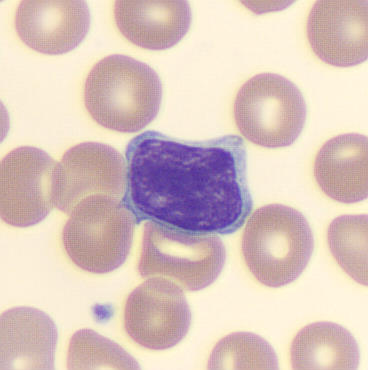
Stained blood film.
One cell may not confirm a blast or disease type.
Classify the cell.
This is a chronic lymphocytic leukemia cell.